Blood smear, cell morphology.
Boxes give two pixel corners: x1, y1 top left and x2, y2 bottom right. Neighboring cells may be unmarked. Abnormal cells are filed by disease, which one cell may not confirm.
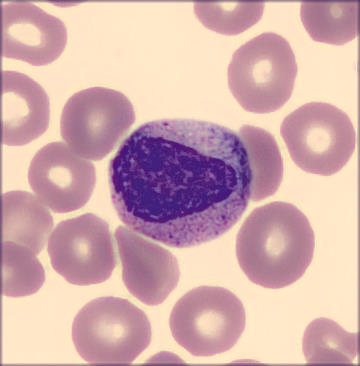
x1=108 y1=115 x2=254 y2=248: myelocyte